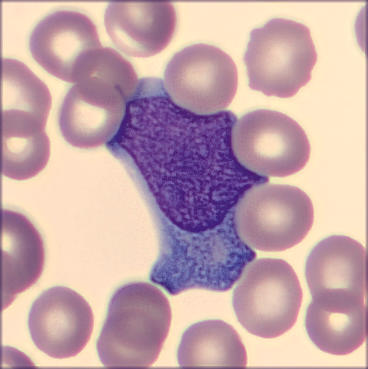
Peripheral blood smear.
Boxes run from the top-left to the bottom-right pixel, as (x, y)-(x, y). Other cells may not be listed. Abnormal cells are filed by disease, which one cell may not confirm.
Monoblast: (102, 79)-(260, 297)